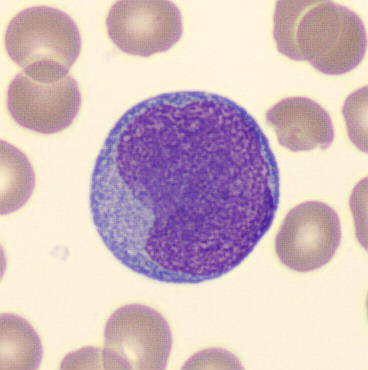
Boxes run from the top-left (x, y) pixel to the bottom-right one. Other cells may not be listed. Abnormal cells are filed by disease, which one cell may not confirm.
Blood smear, cell morphology.
(85, 84) to (280, 290): monoblast